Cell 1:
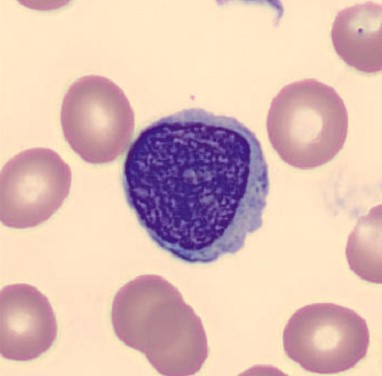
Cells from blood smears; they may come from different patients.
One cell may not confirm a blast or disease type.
Mantle cell lymphoma cell.
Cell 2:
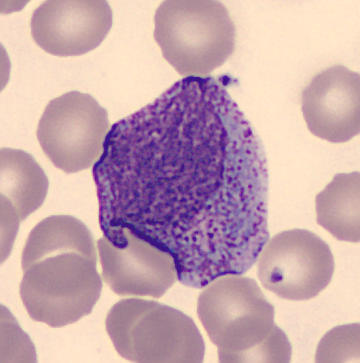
Promyelocyte.
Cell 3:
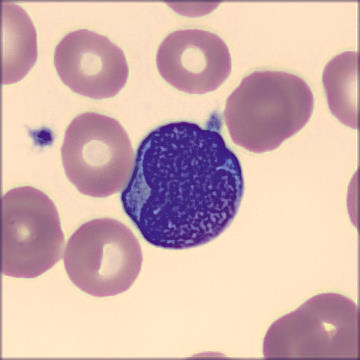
Undifferentiated blast.
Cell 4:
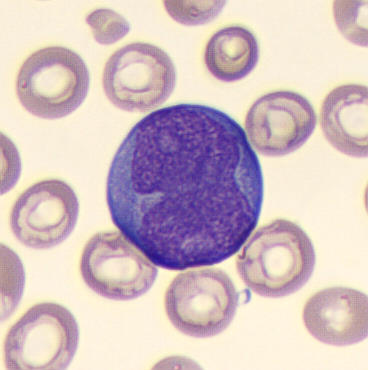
Acute promyelocytic leukemia (AML-M3) cell.